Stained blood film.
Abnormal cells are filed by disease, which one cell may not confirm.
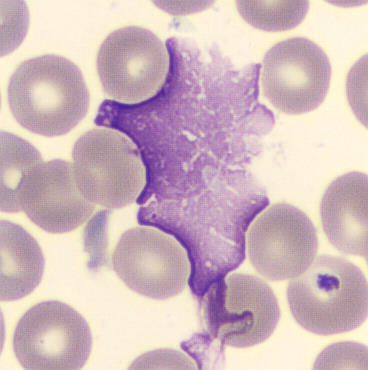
Cell type: lysed cell.